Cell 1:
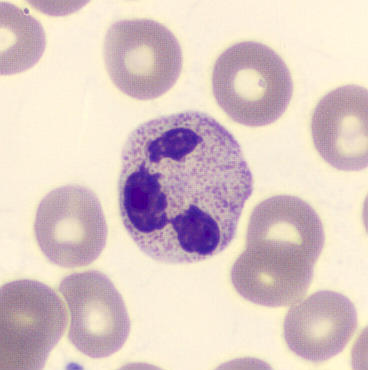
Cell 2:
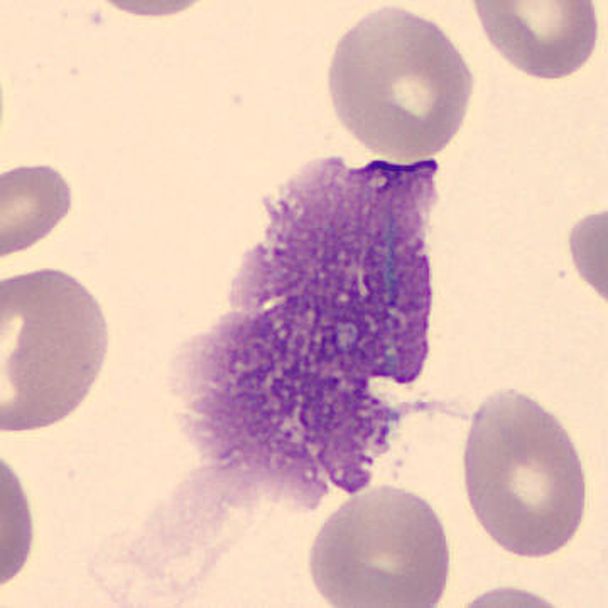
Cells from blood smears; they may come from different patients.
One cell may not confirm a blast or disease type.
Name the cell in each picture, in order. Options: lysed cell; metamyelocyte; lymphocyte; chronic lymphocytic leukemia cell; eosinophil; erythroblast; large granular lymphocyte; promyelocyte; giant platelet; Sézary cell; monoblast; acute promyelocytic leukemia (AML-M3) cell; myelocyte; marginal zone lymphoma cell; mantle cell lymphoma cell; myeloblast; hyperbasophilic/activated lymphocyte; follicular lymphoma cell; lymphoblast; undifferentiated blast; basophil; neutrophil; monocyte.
Cell 1: neutrophil
Cell 2: lysed cell